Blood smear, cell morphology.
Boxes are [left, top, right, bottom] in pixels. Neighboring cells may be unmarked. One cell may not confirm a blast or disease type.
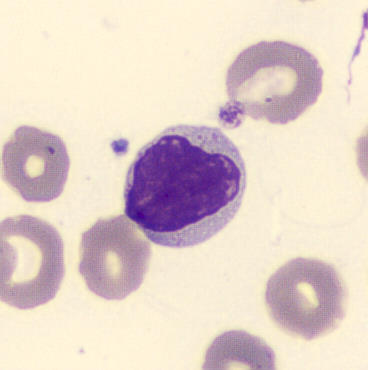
[122, 122, 249, 250]: lymphocyte